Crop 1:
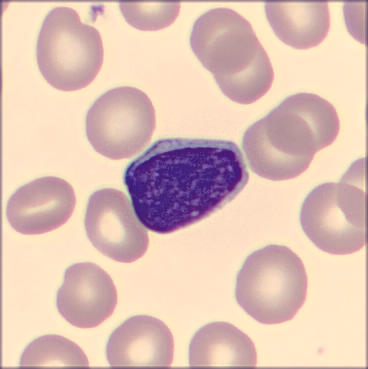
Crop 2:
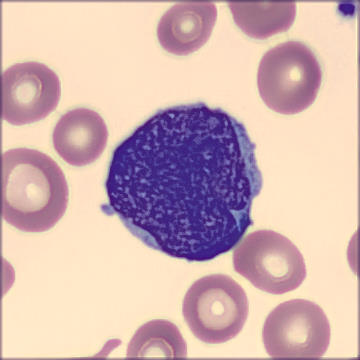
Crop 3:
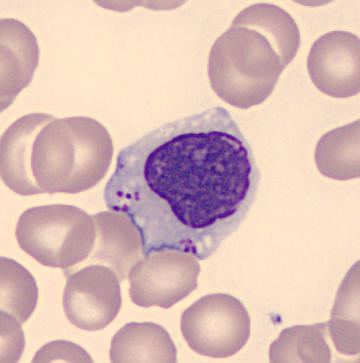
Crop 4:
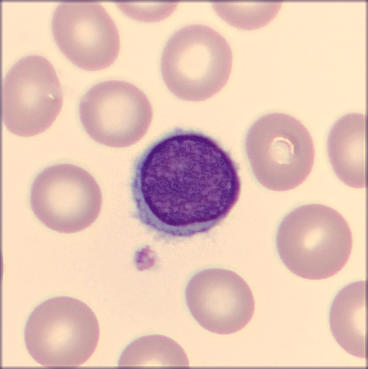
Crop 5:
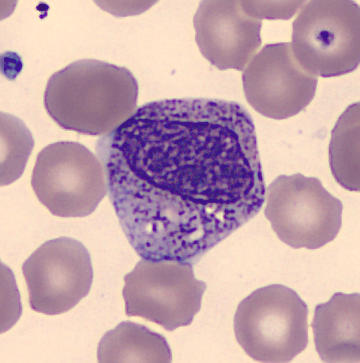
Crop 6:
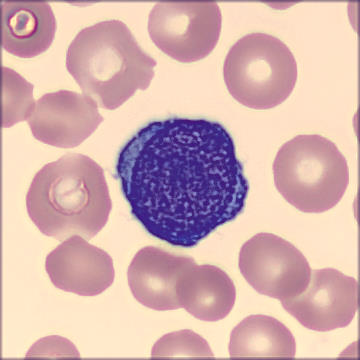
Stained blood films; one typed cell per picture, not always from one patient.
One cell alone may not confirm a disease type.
Crop 1: chronic lymphocytic leukemia cell
Crop 2: undifferentiated blast
Crop 3: large granular lymphocyte
Crop 4: marginal zone lymphoma cell
Crop 5: myelocyte
Crop 6: lymphoblast